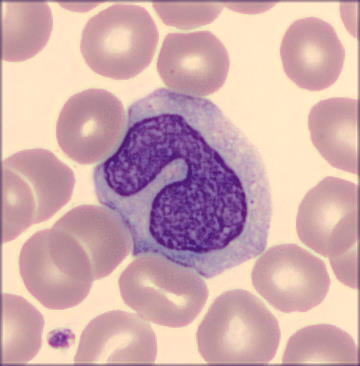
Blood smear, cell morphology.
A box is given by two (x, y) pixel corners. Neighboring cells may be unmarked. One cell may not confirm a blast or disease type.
(95, 88)-(269, 281): monocyte